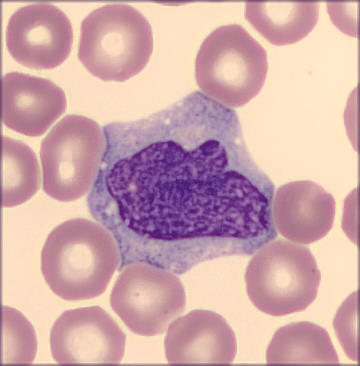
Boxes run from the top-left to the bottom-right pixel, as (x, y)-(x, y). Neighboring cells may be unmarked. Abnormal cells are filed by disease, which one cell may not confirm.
Blood smear, cell morphology.
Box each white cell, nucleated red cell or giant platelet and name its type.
Monocyte: (84, 89)-(277, 278)